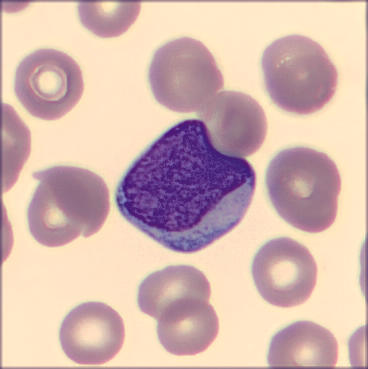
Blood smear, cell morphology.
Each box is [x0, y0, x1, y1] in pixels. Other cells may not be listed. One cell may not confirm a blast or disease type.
Undifferentiated blast: [112, 118, 258, 256]